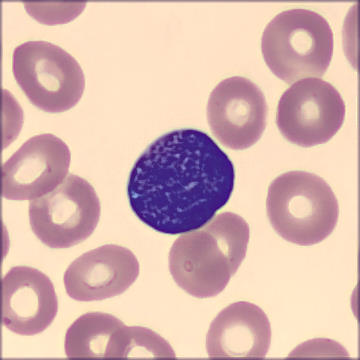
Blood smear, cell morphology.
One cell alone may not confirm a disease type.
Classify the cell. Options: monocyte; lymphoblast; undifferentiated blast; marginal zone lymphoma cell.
Undifferentiated blast.